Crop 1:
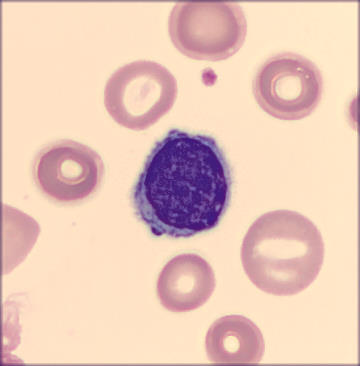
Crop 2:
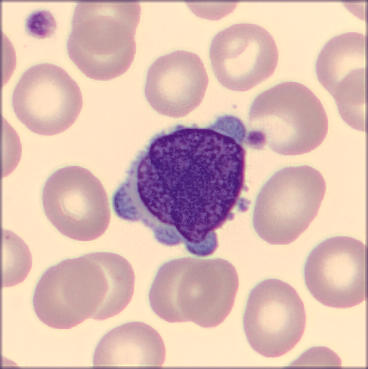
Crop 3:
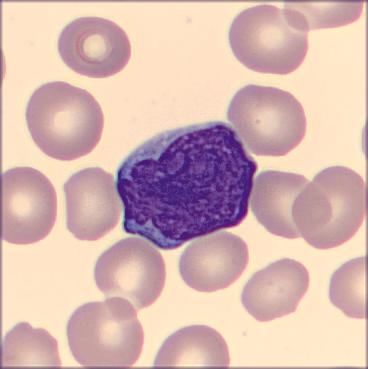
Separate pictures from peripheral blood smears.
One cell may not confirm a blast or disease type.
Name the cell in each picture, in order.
Crop 1: chronic lymphocytic leukemia cell
Crop 2: Sézary cell
Crop 3: lymphoblast